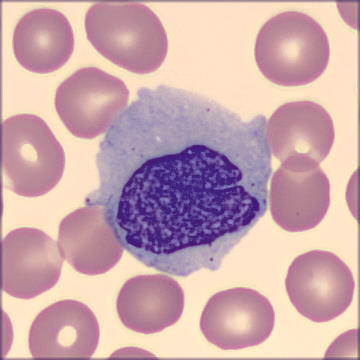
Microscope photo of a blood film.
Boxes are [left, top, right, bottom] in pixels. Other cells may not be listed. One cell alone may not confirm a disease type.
[97, 85, 268, 279]: monocyte